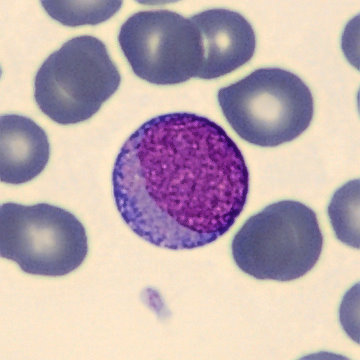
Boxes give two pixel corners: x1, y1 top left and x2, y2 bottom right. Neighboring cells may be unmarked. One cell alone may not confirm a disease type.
Peripheral blood smear.
x1=108 y1=110 x2=251 y2=253: undifferentiated blast